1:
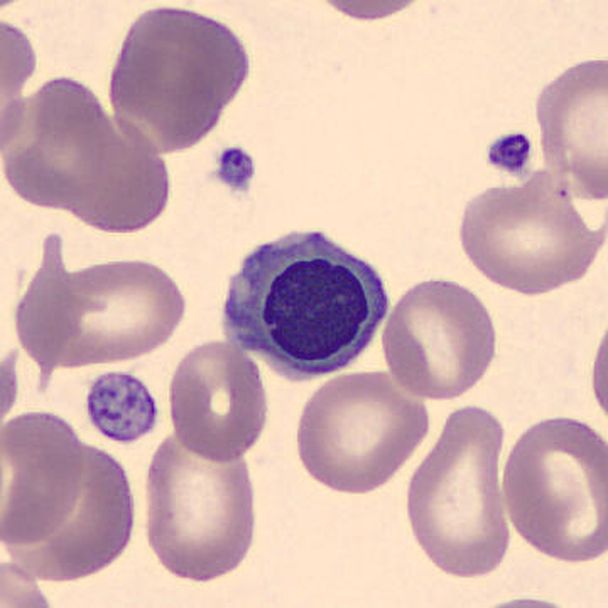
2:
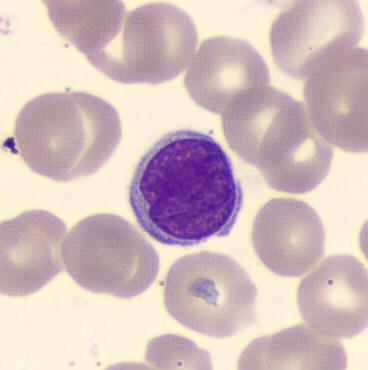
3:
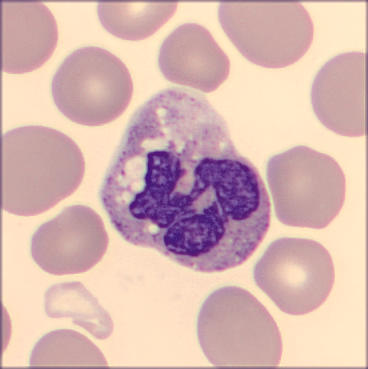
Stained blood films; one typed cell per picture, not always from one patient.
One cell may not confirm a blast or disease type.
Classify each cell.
1: erythroblast
2: Sézary cell
3: neutrophil